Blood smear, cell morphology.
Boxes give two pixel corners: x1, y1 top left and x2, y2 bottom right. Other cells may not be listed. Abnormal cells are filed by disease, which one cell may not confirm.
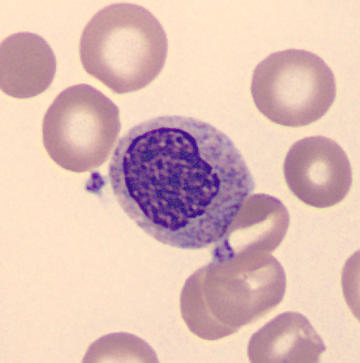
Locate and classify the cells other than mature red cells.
Myelocyte: x1=109 y1=113 x2=254 y2=251